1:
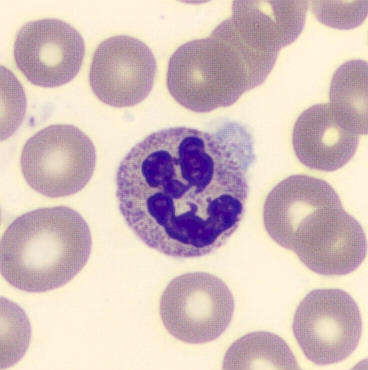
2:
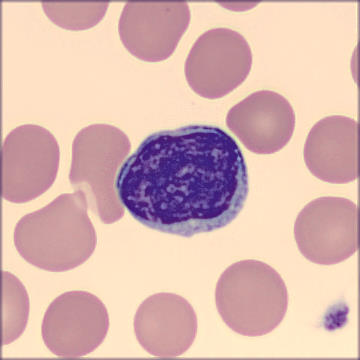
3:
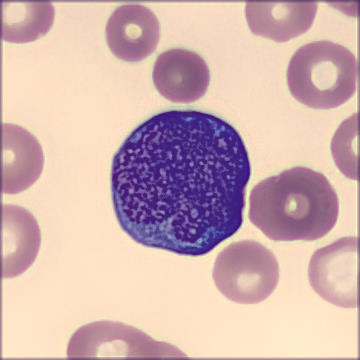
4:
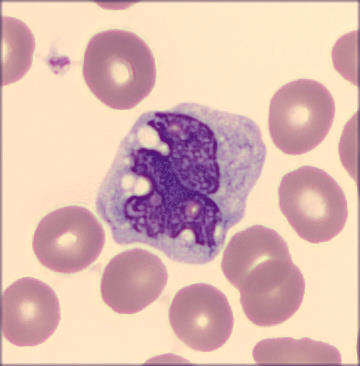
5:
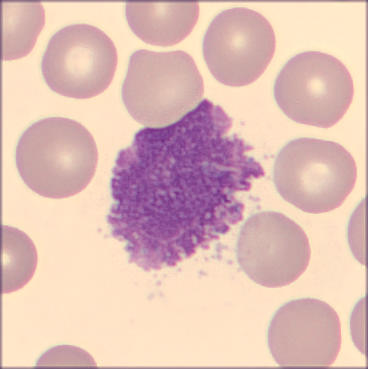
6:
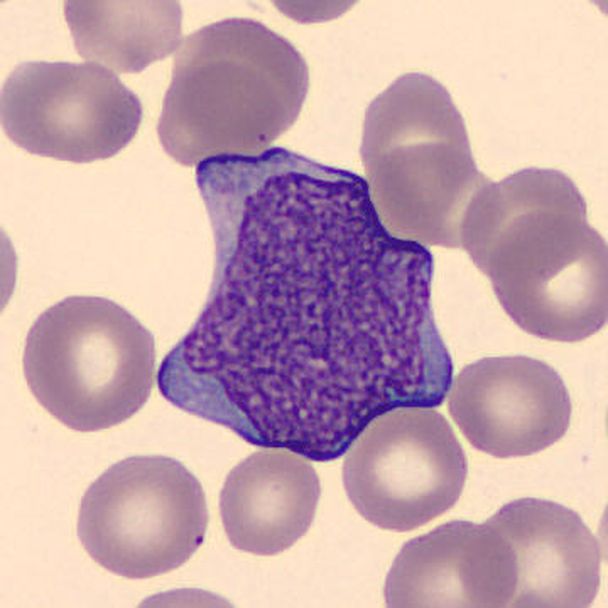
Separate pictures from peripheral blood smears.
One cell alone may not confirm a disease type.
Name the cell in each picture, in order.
1: neutrophil
2: chronic lymphocytic leukemia cell
3: undifferentiated blast
4: monocyte
5: lysed cell
6: myeloblast